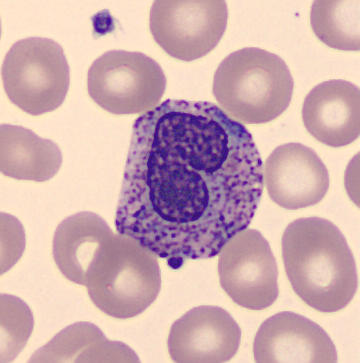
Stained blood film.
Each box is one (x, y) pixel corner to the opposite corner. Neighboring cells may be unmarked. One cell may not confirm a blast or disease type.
(113, 96) to (263, 263): metamyelocyte